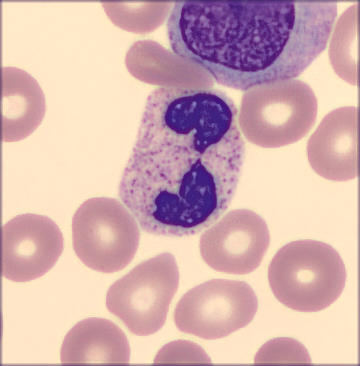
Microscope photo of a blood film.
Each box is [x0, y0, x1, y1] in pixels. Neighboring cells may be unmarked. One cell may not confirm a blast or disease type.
Neutrophil: [119, 82, 246, 240]
Neutrophil: [176, 0, 306, 71]